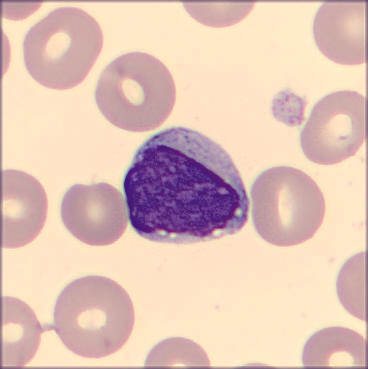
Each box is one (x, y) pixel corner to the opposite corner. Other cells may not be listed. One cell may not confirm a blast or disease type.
Stained blood film.
(120, 125) to (249, 247): chronic lymphocytic leukemia cell